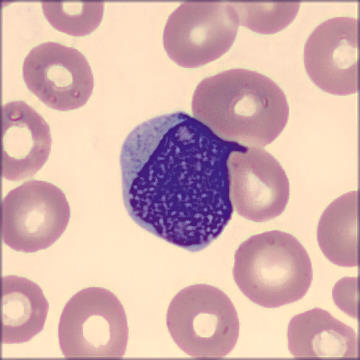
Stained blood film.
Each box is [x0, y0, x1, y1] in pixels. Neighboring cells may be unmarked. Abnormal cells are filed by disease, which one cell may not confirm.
Undifferentiated blast: [119, 110, 235, 253]